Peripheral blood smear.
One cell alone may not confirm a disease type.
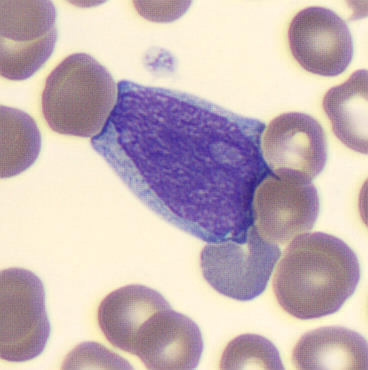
This is a myeloblast.